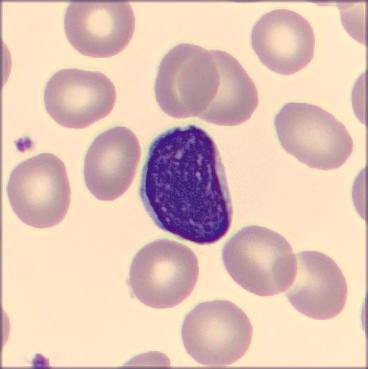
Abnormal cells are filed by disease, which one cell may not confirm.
Microscope photo of a blood film.
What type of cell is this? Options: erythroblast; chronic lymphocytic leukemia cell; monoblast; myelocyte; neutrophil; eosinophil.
Chronic lymphocytic leukemia cell.